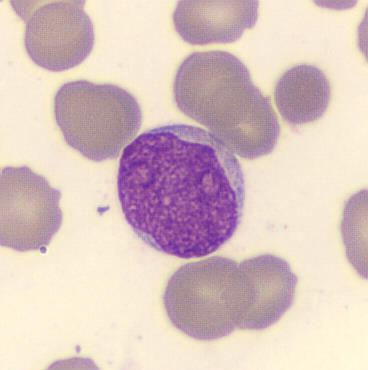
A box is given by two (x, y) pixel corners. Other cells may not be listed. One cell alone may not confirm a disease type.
Peripheral blood smear.
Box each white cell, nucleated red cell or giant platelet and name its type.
Myeloblast: (113, 121)-(247, 261)